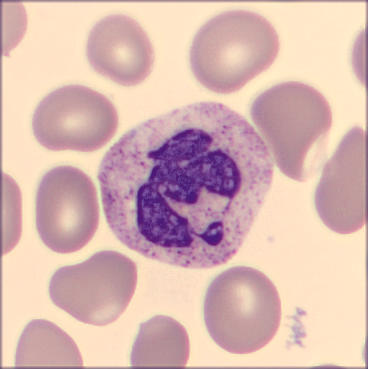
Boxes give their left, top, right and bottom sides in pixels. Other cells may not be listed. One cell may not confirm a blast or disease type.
Blood smear, cell morphology.
Neutrophil: left=95, top=100, right=274, bottom=272